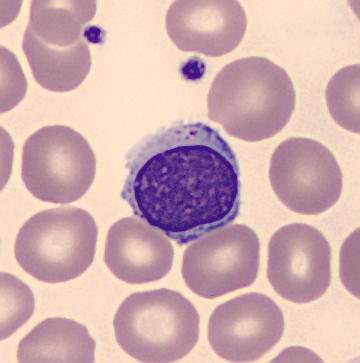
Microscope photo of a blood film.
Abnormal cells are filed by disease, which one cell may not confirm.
The cell is a large granular lymphocyte.